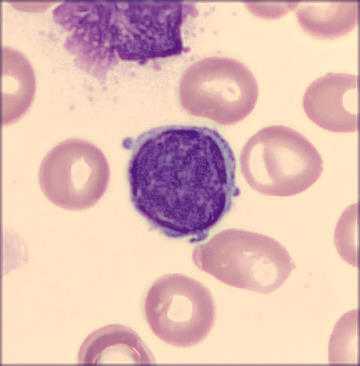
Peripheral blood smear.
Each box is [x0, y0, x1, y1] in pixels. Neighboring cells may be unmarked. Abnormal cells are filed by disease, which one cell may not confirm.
Chronic lymphocytic leukemia cell: [125, 122, 236, 241]